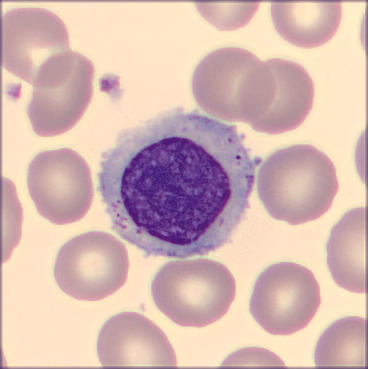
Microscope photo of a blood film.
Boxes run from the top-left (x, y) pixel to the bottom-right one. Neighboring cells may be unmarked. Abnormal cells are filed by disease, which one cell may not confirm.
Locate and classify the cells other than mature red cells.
Large granular lymphocyte: (97, 109) to (254, 260)